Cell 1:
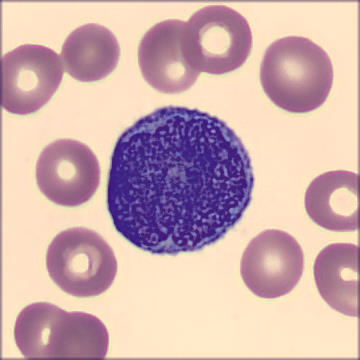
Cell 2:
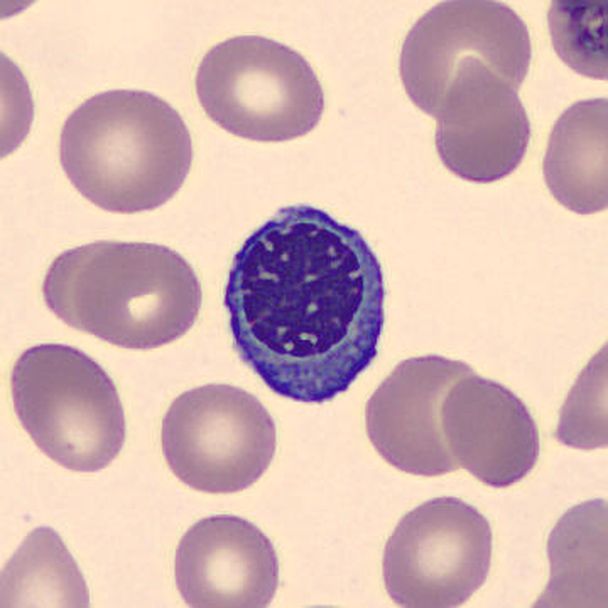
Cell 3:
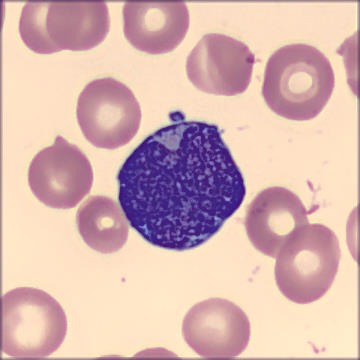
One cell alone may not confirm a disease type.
Stained blood films; one typed cell per picture, not always from one patient.
Cell 1: acute promyelocytic leukemia (AML-M3) cell
Cell 2: erythroblast
Cell 3: acute promyelocytic leukemia (AML-M3) cell